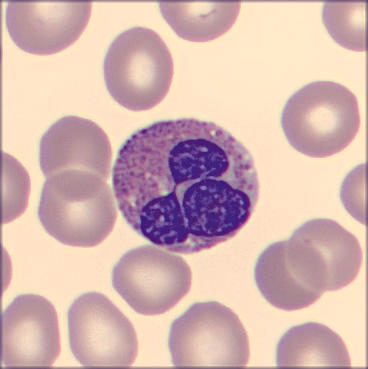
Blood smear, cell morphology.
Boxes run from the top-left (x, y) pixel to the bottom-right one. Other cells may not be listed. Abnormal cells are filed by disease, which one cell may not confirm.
Eosinophil: (110, 115) to (261, 258)